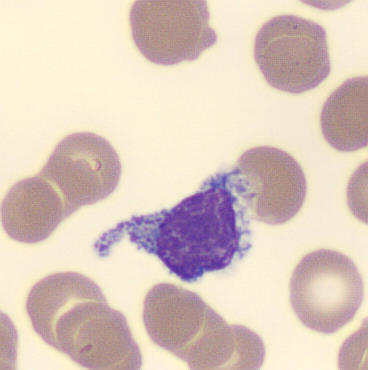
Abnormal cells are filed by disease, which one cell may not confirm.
Peripheral blood smear.
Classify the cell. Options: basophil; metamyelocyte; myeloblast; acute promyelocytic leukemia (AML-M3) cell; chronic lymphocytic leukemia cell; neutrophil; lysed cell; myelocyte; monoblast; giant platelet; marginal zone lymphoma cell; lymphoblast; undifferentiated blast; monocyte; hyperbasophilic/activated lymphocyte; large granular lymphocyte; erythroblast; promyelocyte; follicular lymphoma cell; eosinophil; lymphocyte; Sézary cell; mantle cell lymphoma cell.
Large granular lymphocyte.